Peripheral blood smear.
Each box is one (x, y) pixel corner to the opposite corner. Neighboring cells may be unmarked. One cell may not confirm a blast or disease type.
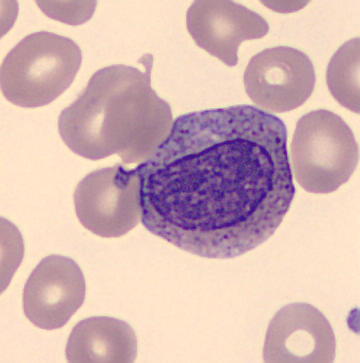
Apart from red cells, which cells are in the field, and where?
Myelocyte: (135, 104) to (295, 262)